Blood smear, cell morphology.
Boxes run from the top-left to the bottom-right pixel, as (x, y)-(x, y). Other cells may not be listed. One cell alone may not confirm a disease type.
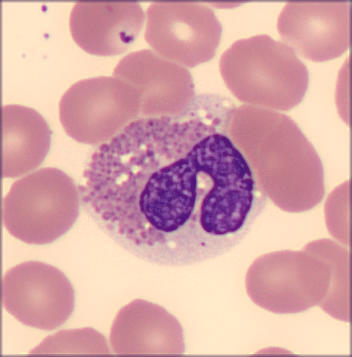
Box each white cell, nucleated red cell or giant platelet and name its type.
Eosinophil: (81, 97)-(259, 270)